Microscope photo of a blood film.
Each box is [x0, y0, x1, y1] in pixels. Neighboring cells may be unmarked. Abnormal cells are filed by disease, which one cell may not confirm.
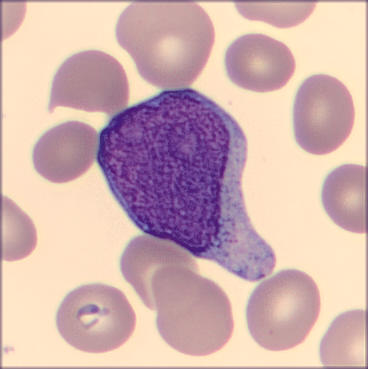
Myeloblast: [95, 86, 264, 281]